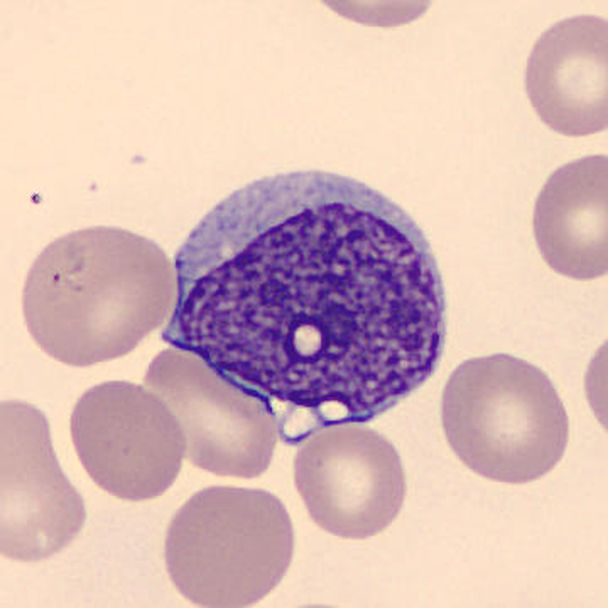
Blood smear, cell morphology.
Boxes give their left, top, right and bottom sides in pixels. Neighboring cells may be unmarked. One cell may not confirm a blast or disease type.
Myeloblast: left=160, top=167, right=453, bottom=442